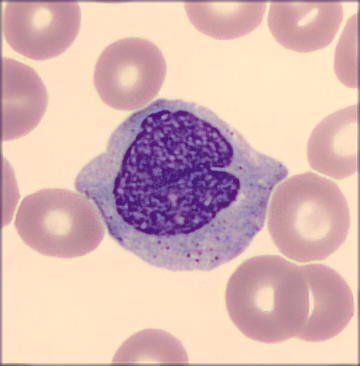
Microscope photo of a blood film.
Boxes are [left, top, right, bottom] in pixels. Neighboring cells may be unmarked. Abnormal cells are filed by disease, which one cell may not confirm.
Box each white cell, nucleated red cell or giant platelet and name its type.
Monocyte: [75, 96, 277, 274]